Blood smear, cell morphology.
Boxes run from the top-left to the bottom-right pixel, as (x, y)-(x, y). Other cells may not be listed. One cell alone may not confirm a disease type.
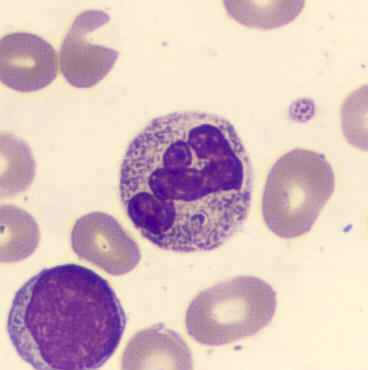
Neutrophil: (116, 105)-(255, 256)